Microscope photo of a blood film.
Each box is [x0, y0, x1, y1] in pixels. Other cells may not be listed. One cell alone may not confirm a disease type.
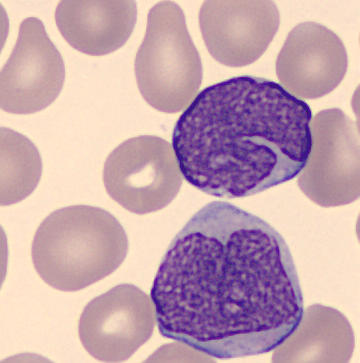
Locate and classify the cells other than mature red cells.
Mantle cell lymphoma cell: [149, 198, 304, 363]
Mantle cell lymphoma cell: [169, 73, 313, 200]